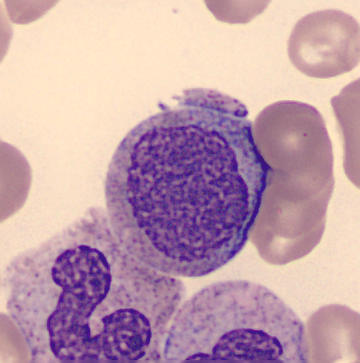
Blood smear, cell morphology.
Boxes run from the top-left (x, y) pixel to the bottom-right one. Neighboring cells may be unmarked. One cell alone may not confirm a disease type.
Monocyte: (103, 87) to (266, 279)